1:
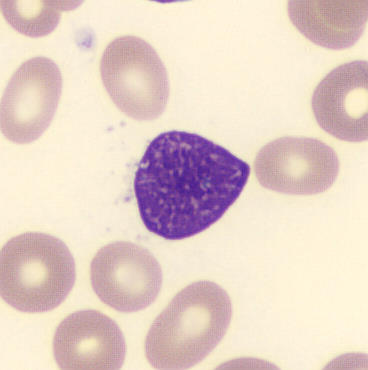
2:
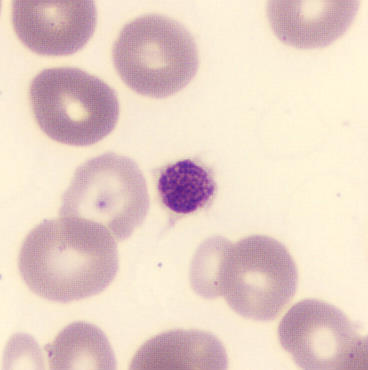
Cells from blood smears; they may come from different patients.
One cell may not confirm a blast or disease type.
1: lysed cell
2: giant platelet